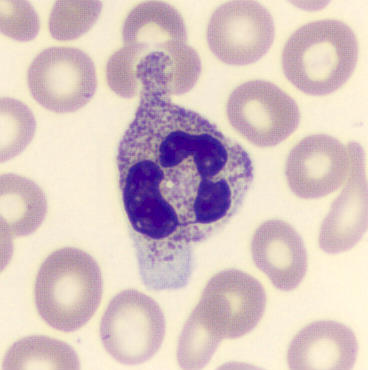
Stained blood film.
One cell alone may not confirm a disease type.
Neutrophil.